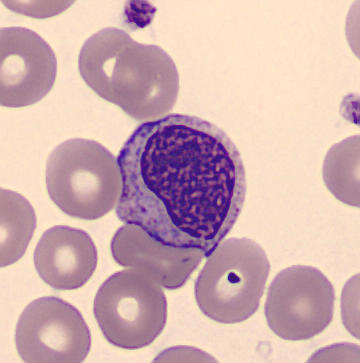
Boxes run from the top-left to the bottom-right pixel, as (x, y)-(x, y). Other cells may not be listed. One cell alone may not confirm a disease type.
Stained blood film.
(111, 111)-(248, 288): myelocyte